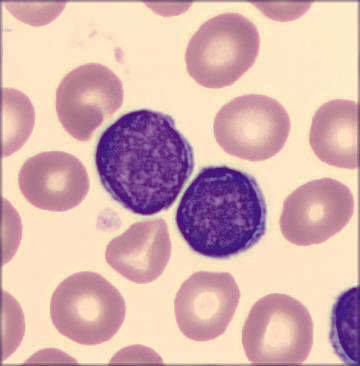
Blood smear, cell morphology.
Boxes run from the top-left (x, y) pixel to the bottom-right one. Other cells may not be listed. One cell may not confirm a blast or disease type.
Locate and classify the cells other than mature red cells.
Chronic lymphocytic leukemia cell: (94, 107) to (193, 214)
Chronic lymphocytic leukemia cell: (175, 163) to (267, 257)